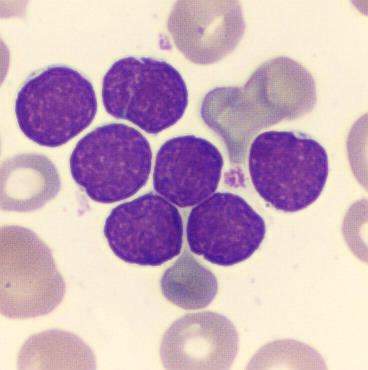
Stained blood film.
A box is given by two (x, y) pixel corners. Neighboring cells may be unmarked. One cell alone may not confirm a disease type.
(13, 62)-(96, 146): follicular lymphoma cell
(94, 172)-(181, 269): follicular lymphoma cell
(100, 54)-(189, 134): follicular lymphoma cell
(185, 192)-(265, 264): follicular lymphoma cell
(246, 127)-(331, 212): follicular lymphoma cell
5 cells are marked: follicular lymphoma cell (5).